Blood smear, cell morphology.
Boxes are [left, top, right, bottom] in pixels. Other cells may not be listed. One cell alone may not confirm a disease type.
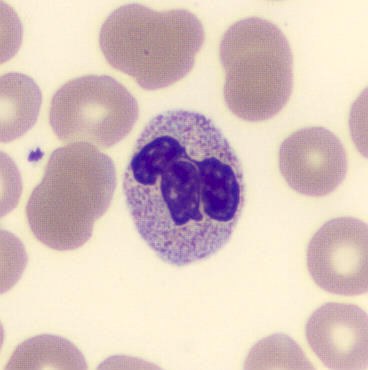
[122, 108, 249, 268]: neutrophil